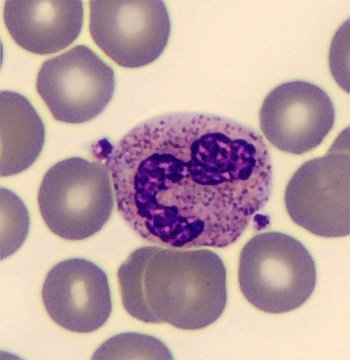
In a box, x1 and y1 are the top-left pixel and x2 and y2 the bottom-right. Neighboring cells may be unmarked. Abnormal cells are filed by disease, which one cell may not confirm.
Microscope photo of a blood film.
Neutrophil: x1=108 y1=107 x2=272 y2=251